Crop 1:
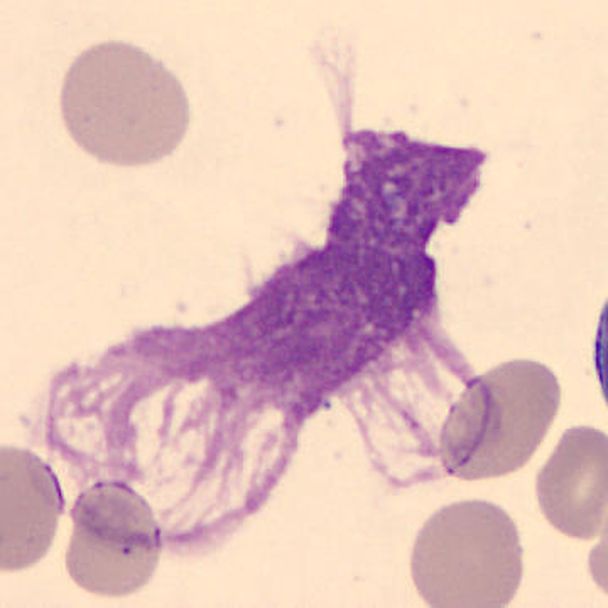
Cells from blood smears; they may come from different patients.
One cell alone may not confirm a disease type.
Lysed cell.
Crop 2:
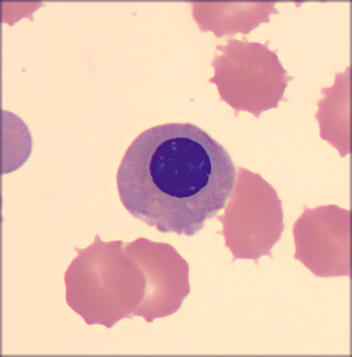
Erythroblast.